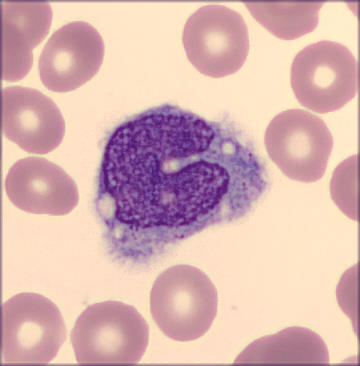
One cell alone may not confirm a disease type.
Peripheral blood smear.
Classified as a monocyte.